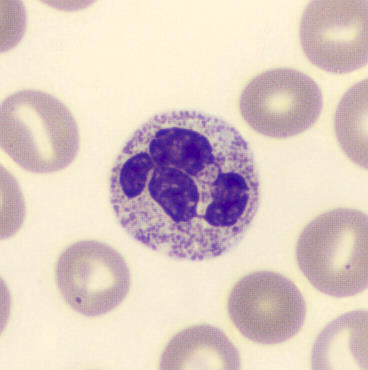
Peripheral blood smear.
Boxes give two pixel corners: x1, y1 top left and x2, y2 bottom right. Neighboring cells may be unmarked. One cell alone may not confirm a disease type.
x1=107 y1=107 x2=264 y2=264: neutrophil